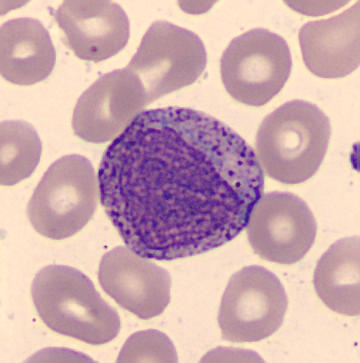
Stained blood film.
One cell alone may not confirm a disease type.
Promyelocyte.